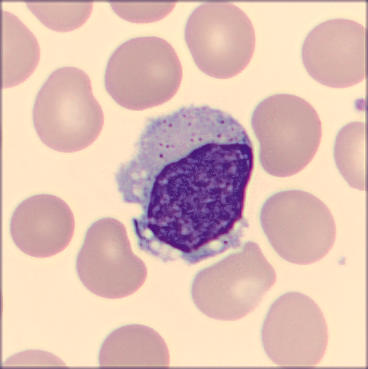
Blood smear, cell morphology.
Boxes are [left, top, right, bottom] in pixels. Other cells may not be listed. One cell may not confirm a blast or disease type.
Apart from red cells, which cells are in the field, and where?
Large granular lymphocyte: [116, 105, 257, 266]